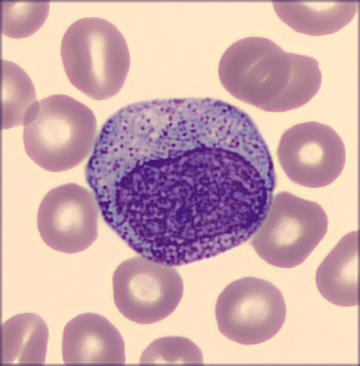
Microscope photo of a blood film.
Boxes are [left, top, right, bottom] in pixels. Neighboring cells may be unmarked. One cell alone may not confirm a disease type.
Myelocyte: [85, 93, 275, 268]